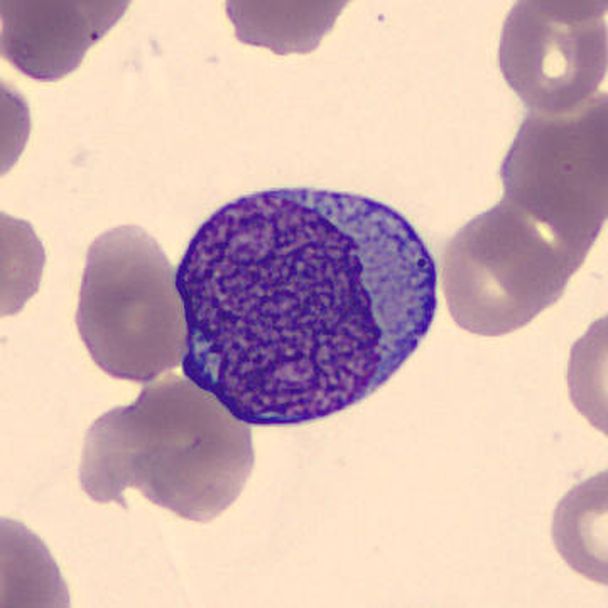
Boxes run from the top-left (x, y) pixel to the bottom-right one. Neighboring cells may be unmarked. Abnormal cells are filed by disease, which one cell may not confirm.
Blood smear, cell morphology.
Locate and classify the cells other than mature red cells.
Myeloblast: (171, 183) to (441, 429)